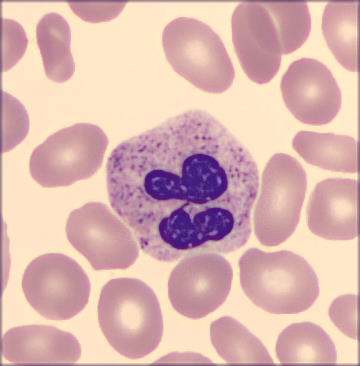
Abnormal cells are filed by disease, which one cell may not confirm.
Stained blood film.
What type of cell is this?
Neutrophil.